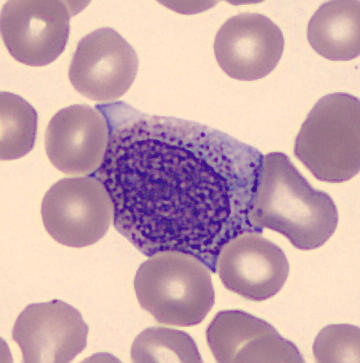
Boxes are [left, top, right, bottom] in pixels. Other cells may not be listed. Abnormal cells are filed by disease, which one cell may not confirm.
Blood smear, cell morphology.
Myelocyte: [92, 103, 265, 275]